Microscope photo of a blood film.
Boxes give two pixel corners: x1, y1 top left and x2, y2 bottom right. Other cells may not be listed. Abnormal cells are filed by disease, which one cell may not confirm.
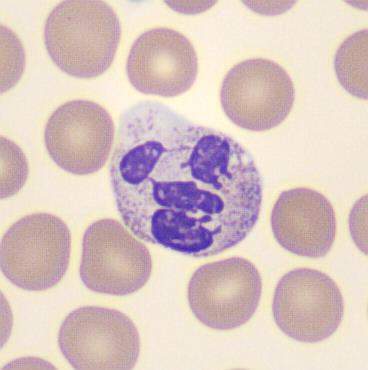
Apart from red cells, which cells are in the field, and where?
Neutrophil: x1=107 y1=100 x2=265 y2=259